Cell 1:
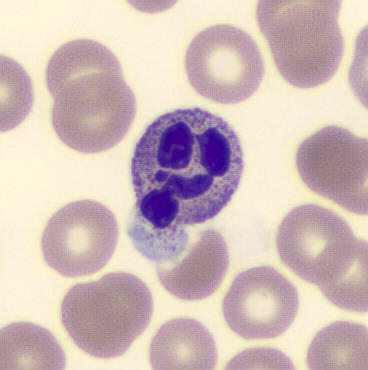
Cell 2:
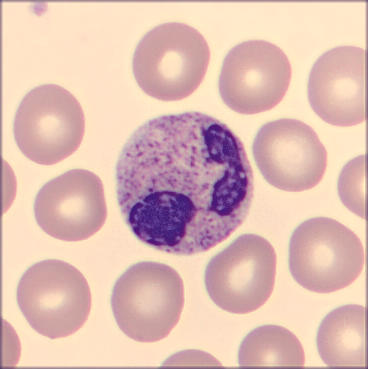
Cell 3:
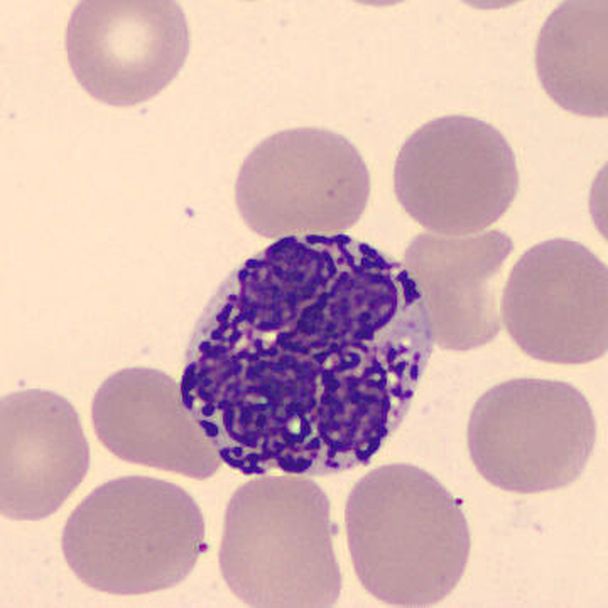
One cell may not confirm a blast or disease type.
Separate pictures from peripheral blood smears.
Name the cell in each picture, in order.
Cell 1: neutrophil
Cell 2: neutrophil
Cell 3: basophil